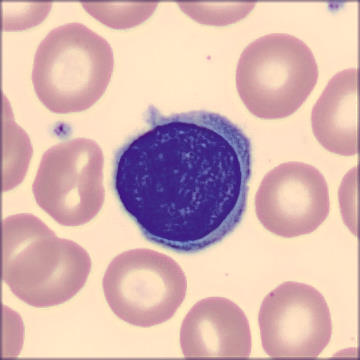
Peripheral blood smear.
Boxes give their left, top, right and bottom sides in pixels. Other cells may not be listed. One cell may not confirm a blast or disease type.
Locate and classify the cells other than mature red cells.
Sézary cell: left=112, top=107, right=254, bottom=254